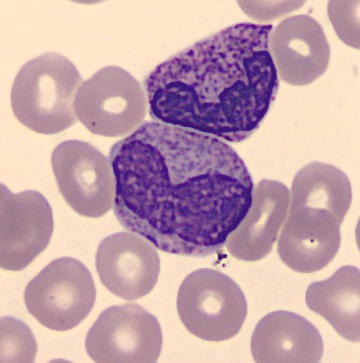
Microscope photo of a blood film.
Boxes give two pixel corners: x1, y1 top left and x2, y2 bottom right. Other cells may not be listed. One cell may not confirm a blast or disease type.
Metamyelocyte: x1=105 y1=119 x2=254 y2=258